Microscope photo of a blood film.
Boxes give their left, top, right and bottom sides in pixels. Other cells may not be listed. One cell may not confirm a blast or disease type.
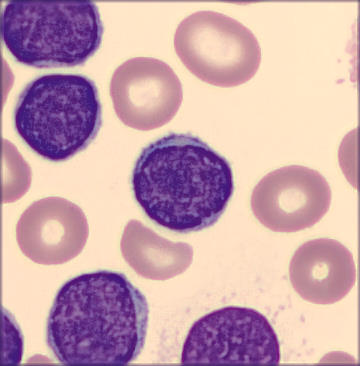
4 cells are marked: chronic lymphocytic leukemia cell (4).
left=0, top=0, right=131, bottom=52: chronic lymphocytic leukemia cell
left=11, top=72, right=104, bottom=161: chronic lymphocytic leukemia cell
left=45, top=268, right=148, bottom=365: chronic lymphocytic leukemia cell
left=127, top=131, right=235, bottom=233: chronic lymphocytic leukemia cell